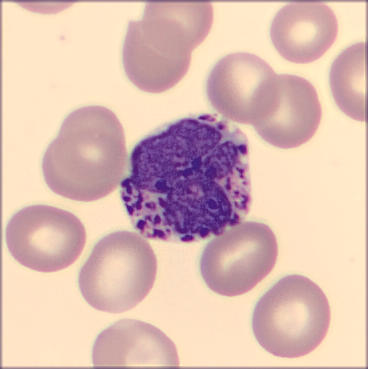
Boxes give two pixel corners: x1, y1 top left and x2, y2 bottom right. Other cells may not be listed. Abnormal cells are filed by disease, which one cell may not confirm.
Blood smear, cell morphology.
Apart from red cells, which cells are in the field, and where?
Basophil: x1=120 y1=111 x2=253 y2=245